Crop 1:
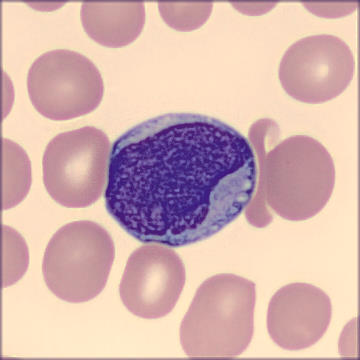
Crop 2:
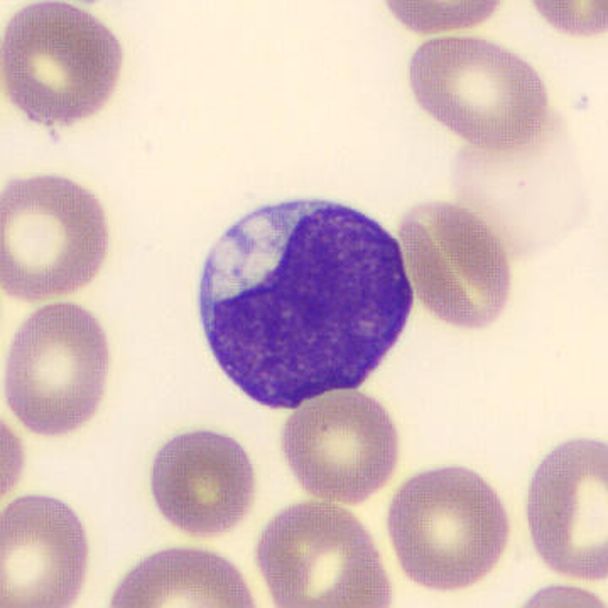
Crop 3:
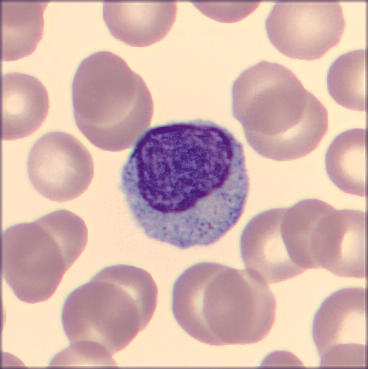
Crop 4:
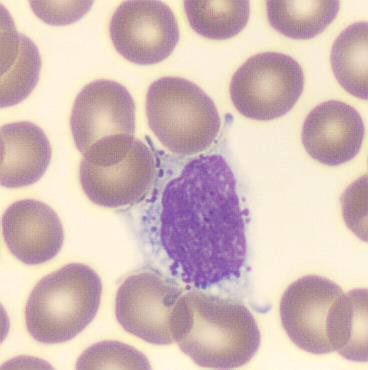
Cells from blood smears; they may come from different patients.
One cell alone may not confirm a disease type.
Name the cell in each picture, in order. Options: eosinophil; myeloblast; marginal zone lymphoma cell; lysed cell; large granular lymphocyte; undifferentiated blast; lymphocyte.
Crop 1: myeloblast
Crop 2: undifferentiated blast
Crop 3: lymphocyte
Crop 4: large granular lymphocyte